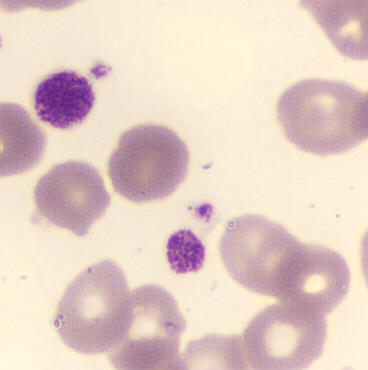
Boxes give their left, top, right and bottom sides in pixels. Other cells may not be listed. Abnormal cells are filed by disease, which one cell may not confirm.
Blood smear, cell morphology.
left=30, top=69, right=97, bottom=128: giant platelet